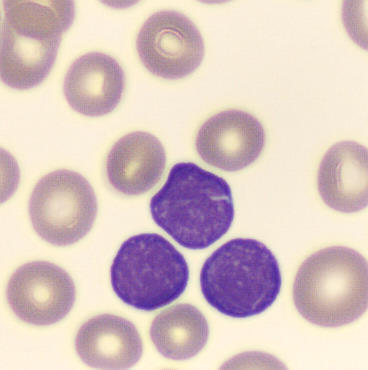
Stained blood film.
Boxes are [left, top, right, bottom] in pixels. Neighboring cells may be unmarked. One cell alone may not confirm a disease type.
3 cells are marked: follicular lymphoma cell (3).
Follicular lymphoma cell: [108, 229, 188, 311]
Follicular lymphoma cell: [148, 160, 237, 250]
Follicular lymphoma cell: [197, 236, 284, 318]